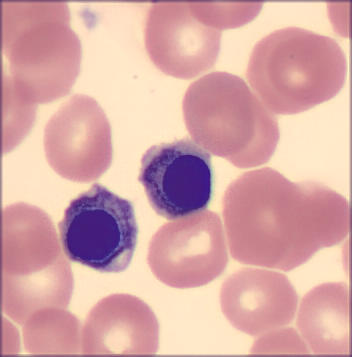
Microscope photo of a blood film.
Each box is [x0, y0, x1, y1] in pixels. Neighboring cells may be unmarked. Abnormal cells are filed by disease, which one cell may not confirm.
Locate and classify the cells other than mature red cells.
Erythroblast: [59, 182, 140, 272]
Erythroblast: [138, 140, 216, 218]